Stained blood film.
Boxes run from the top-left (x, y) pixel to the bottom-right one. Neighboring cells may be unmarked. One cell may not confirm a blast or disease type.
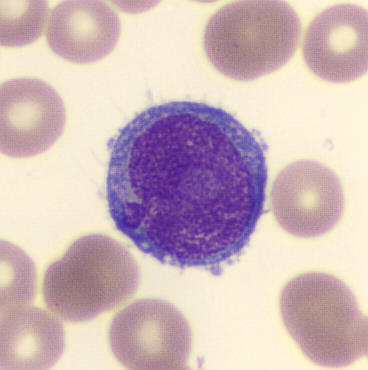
(101, 98) to (271, 276): monoblast